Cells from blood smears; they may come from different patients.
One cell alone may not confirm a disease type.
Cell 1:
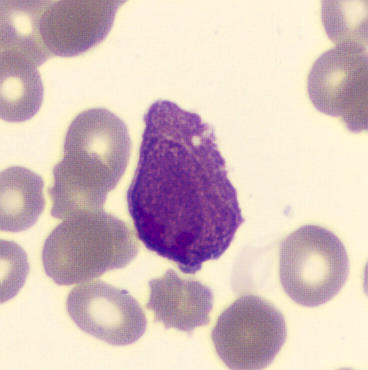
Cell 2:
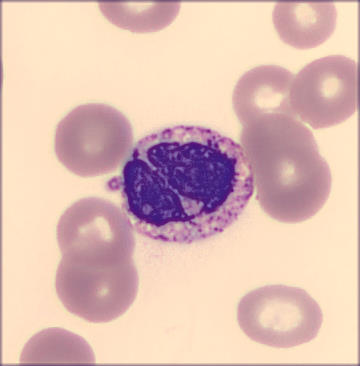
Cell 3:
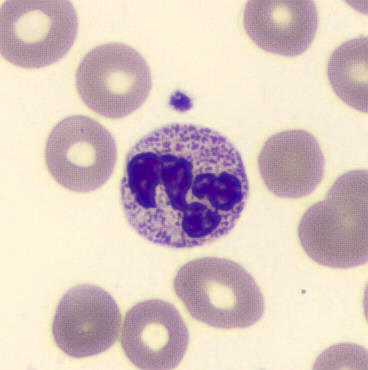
Cell 1: acute promyelocytic leukemia (AML-M3) cell
Cell 2: basophil
Cell 3: neutrophil